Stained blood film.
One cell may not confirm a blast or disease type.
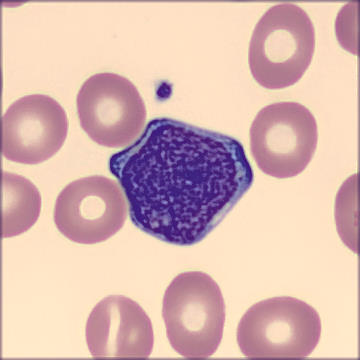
This is an undifferentiated blast.